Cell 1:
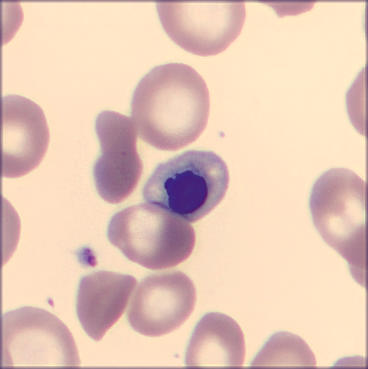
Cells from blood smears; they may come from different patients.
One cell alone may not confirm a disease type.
Erythroblast.
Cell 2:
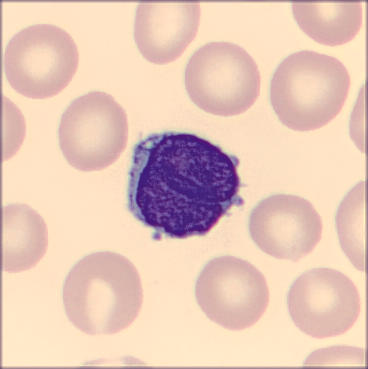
Sézary cell.